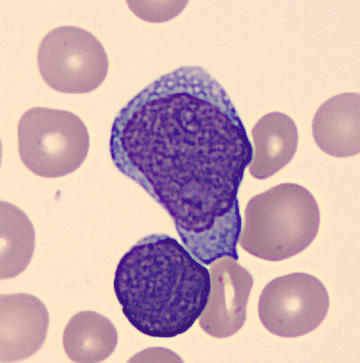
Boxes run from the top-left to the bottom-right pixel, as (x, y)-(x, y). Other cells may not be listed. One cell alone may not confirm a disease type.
Stained blood film.
Lymphoblast: (107, 62)-(252, 265)
Lymphoblast: (112, 232)-(209, 337)